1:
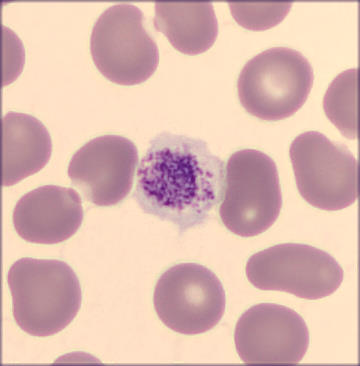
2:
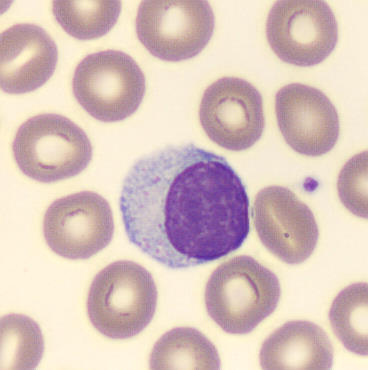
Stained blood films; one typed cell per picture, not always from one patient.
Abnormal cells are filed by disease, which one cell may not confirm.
1: giant platelet
2: large granular lymphocyte